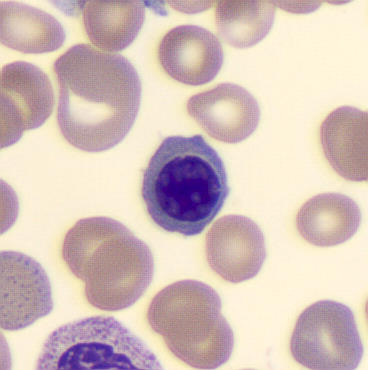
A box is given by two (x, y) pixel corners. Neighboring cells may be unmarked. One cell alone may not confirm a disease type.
Blood smear, cell morphology.
(140, 132)-(231, 237): erythroblast